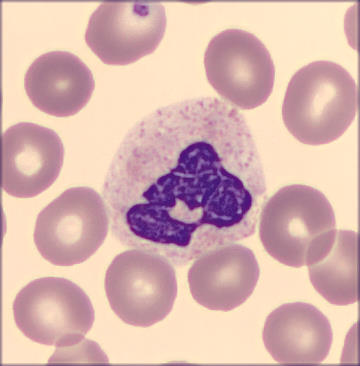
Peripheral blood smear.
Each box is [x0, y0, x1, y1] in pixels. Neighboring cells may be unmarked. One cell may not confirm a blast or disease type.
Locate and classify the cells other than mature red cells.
Neutrophil: [101, 97, 266, 268]